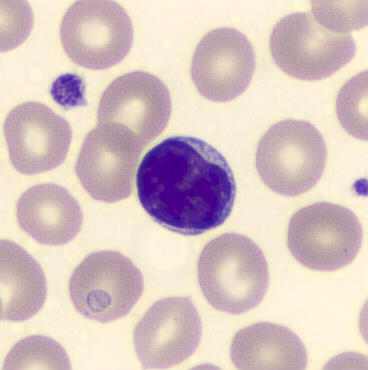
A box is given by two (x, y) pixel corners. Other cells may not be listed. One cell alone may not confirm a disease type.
Stained blood film.
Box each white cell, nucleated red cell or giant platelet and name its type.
Chronic lymphocytic leukemia cell: (134, 133)-(239, 237)